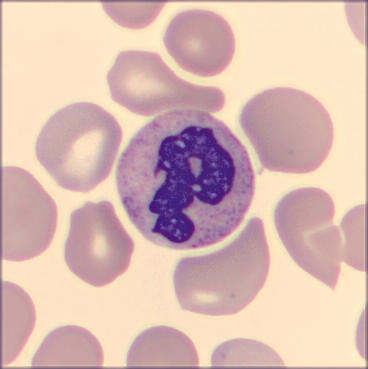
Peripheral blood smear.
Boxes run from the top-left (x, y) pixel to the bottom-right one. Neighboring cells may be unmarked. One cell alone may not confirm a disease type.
Neutrophil: (115, 105) to (255, 252)